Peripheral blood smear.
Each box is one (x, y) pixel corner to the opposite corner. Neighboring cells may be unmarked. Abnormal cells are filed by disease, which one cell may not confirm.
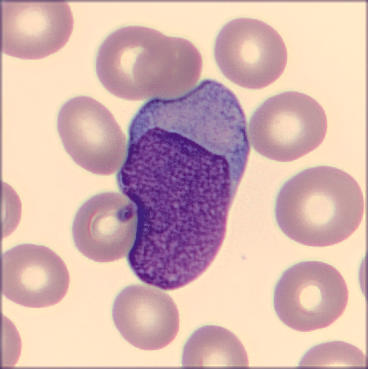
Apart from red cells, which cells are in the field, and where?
Myeloblast: (115, 80) to (252, 292)